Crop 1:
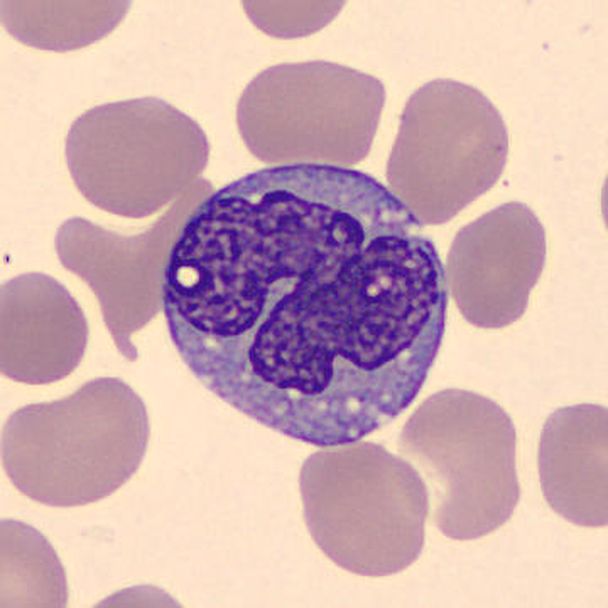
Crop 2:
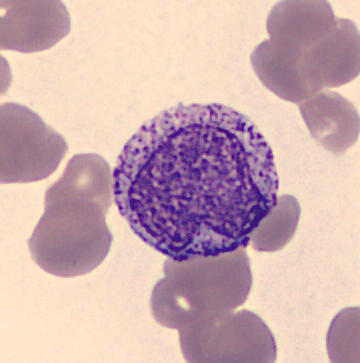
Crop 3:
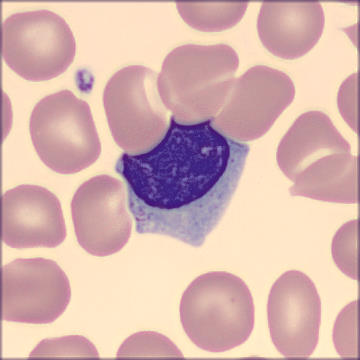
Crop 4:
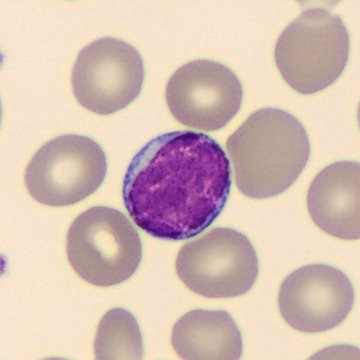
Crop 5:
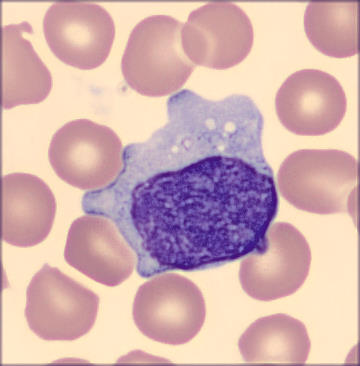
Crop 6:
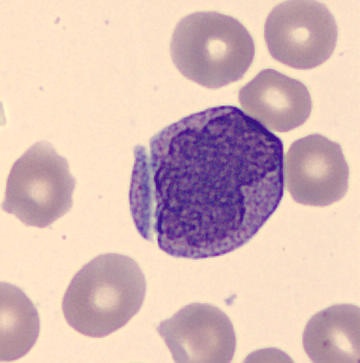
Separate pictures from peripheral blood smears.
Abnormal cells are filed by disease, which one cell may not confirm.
Crop 1: monocyte
Crop 2: metamyelocyte
Crop 3: large granular lymphocyte
Crop 4: chronic lymphocytic leukemia cell
Crop 5: marginal zone lymphoma cell
Crop 6: acute promyelocytic leukemia (AML-M3) cell